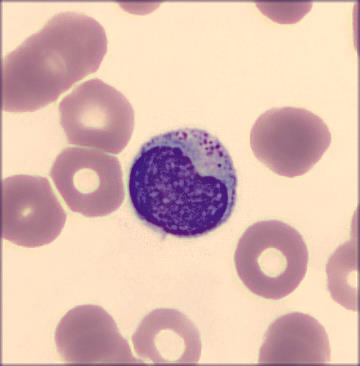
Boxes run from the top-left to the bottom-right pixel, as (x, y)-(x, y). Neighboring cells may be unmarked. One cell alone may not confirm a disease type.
Stained blood film.
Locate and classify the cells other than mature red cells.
Large granular lymphocyte: (126, 124)-(239, 239)